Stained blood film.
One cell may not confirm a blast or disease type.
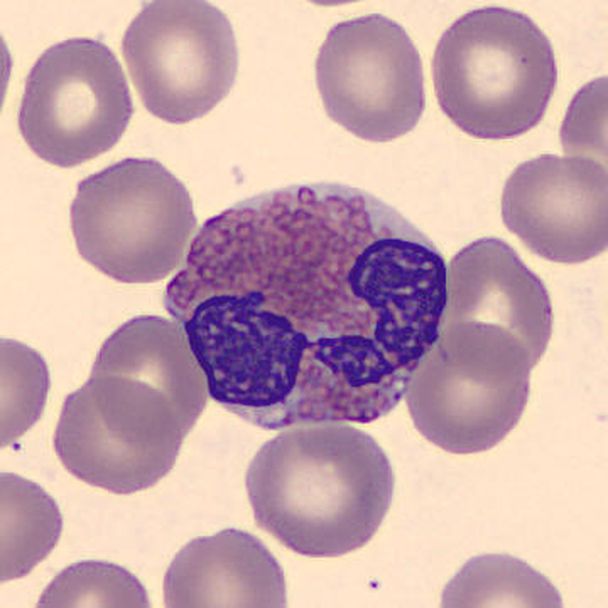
Eosinophil.